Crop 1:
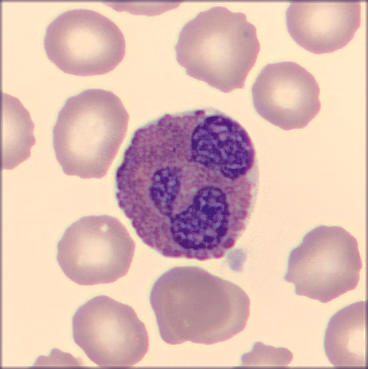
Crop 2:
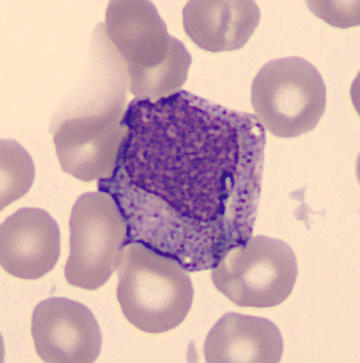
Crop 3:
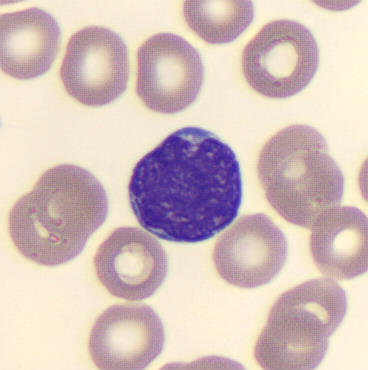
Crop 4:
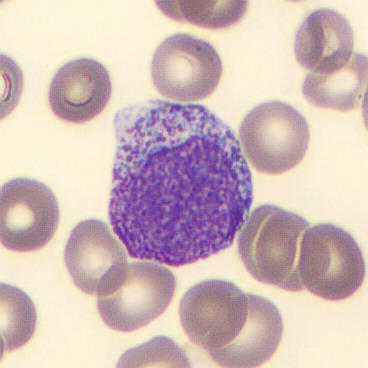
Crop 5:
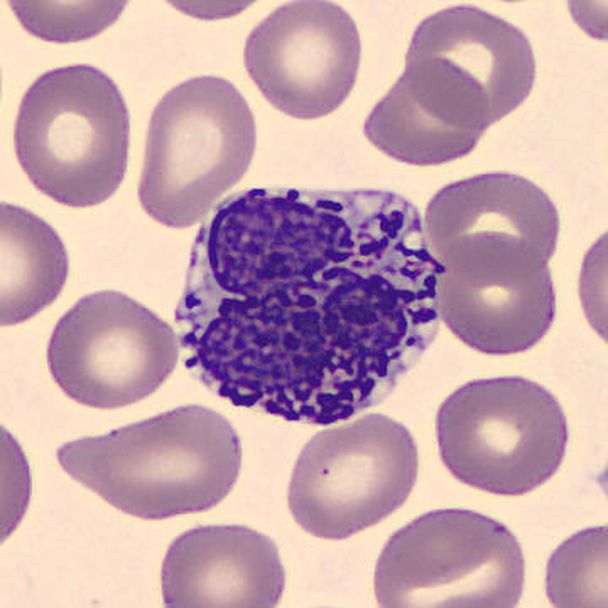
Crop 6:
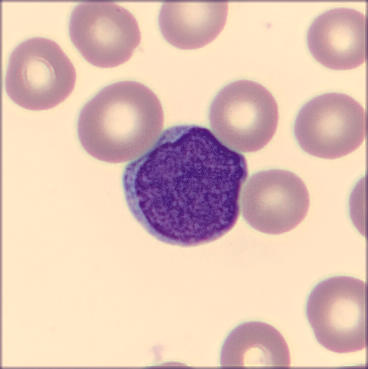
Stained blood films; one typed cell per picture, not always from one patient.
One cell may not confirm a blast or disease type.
Crop 1: eosinophil
Crop 2: myelocyte
Crop 3: lymphoblast
Crop 4: myelocyte
Crop 5: basophil
Crop 6: myeloblast